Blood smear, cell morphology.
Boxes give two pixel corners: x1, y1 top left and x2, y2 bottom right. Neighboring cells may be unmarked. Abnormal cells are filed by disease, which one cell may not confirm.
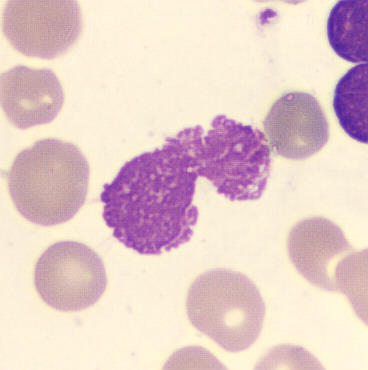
Lysed cell: x1=94 y1=86 x2=276 y2=270